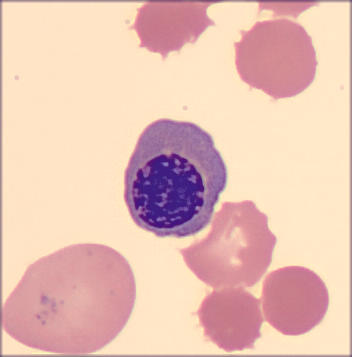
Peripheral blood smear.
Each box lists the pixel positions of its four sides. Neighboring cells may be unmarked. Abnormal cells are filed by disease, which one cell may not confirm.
left=123, top=118, right=228, bottom=240: erythroblast